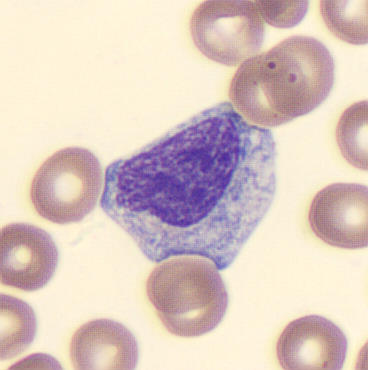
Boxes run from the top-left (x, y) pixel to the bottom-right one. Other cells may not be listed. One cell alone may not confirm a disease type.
Peripheral blood smear.
Myelocyte: (97, 99) to (281, 277)